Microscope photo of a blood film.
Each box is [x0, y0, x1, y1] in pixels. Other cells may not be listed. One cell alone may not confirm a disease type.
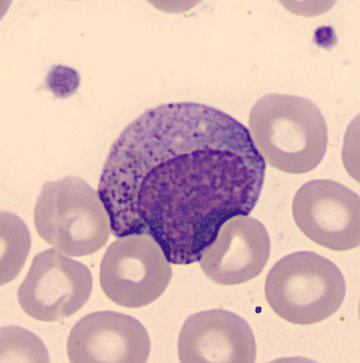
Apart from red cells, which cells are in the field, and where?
Myelocyte: [97, 99, 267, 267]